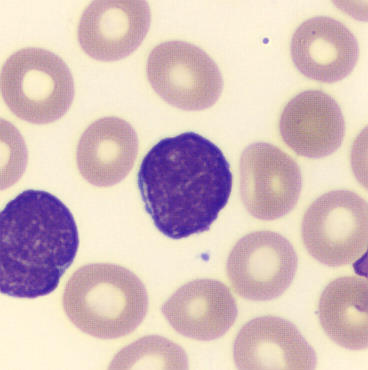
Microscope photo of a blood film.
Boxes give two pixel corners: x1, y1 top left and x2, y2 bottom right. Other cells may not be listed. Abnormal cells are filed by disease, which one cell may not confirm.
x1=0 y1=187 x2=82 y2=297: mantle cell lymphoma cell
x1=136 y1=128 x2=233 y2=240: mantle cell lymphoma cell